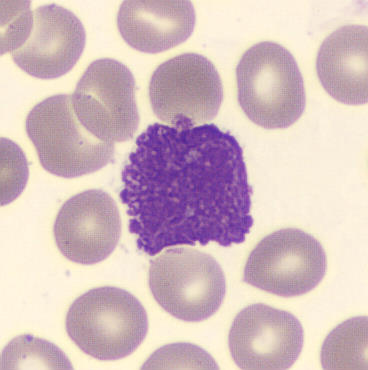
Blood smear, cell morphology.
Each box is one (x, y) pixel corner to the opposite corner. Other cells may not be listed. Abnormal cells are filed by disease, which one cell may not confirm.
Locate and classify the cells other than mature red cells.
Lysed cell: (117, 114) to (257, 262)